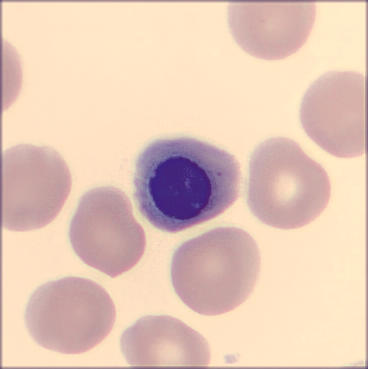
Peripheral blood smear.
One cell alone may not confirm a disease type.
Classified as an erythroblast.